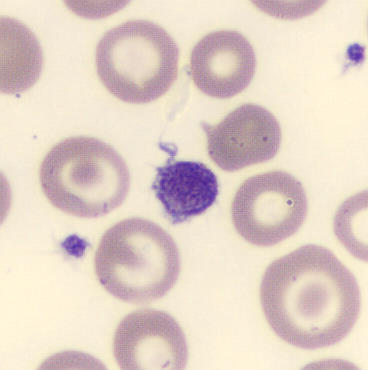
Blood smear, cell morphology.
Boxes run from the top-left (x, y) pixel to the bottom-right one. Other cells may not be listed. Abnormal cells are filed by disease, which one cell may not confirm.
Giant platelet: (151, 158) to (219, 223)